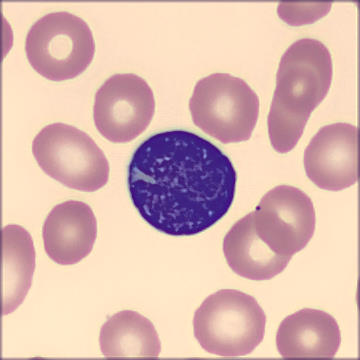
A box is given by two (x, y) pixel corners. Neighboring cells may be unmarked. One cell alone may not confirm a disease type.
Stained blood film.
Undifferentiated blast: (125, 127)-(238, 237)